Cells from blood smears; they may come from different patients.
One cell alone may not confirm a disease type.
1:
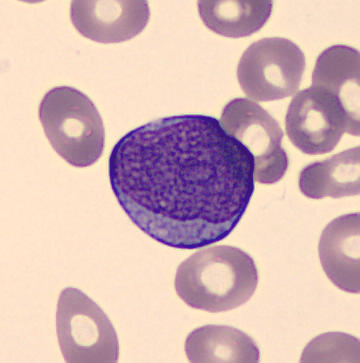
Myeloblast.
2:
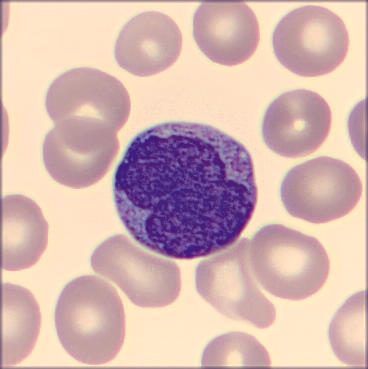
Acute promyelocytic leukemia (AML-M3) cell.
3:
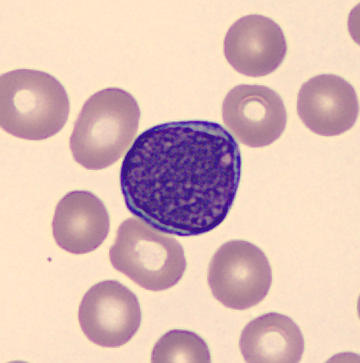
Lymphoblast.
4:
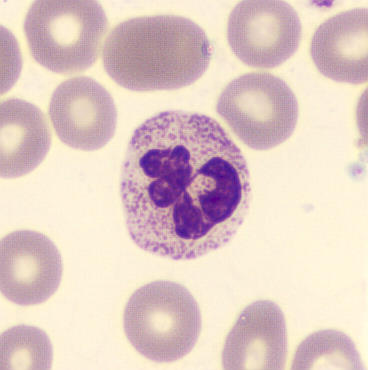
Neutrophil.
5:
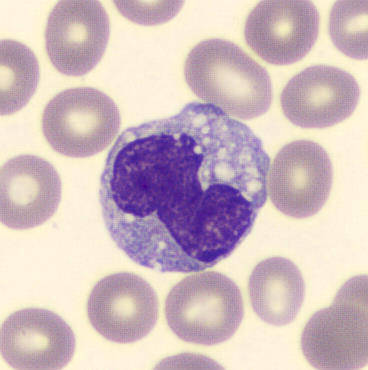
Monocyte.
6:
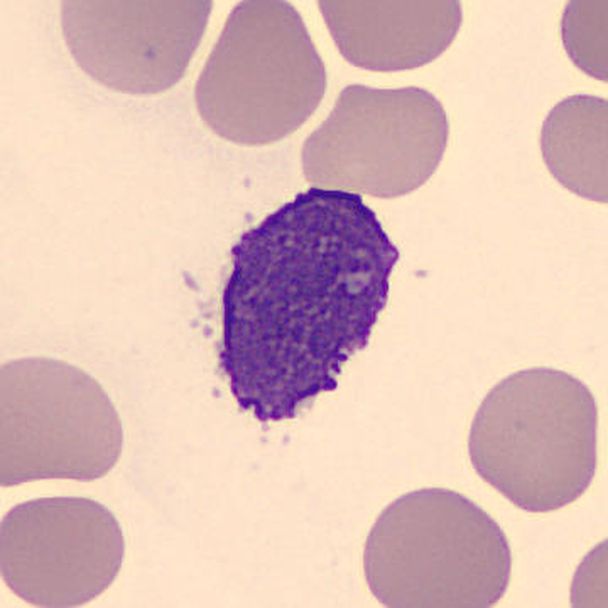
Lysed cell.
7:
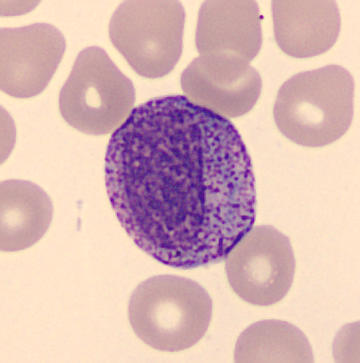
Promyelocyte.
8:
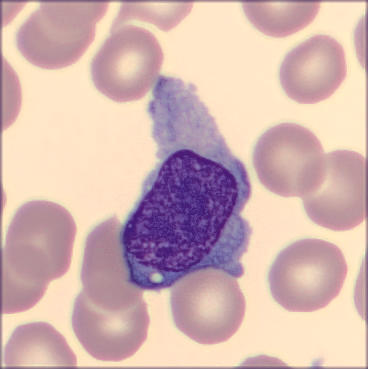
Hyperbasophilic/activated lymphocyte.